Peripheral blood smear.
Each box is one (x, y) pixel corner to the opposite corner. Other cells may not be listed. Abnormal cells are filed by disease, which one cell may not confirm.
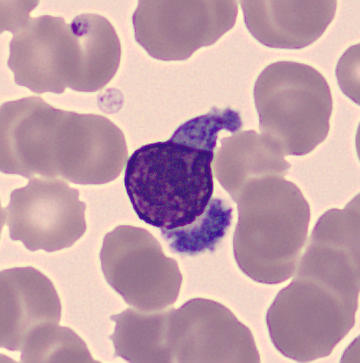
(122, 110) to (231, 254): lymphocyte